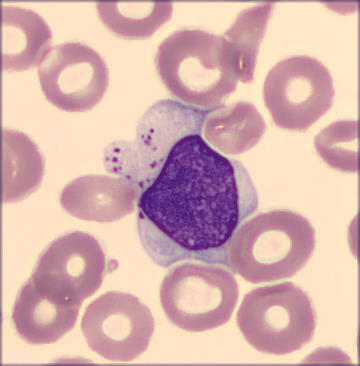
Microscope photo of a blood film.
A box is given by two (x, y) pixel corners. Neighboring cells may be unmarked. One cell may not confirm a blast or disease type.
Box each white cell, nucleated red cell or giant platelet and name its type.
Large granular lymphocyte: (137, 134)-(244, 269)